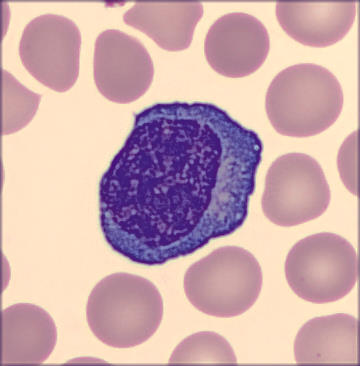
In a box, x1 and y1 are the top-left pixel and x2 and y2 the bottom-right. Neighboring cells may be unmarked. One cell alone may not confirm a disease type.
Blood smear, cell morphology.
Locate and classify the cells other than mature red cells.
Hyperbasophilic/activated lymphocyte: x1=96 y1=97 x2=260 y2=265